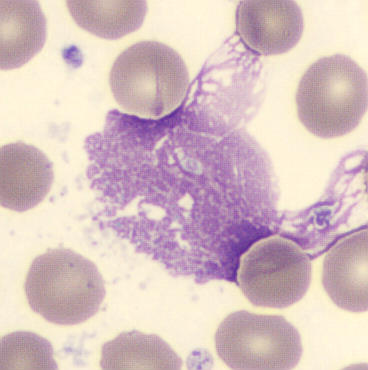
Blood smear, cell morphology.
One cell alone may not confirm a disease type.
Lysed cell.